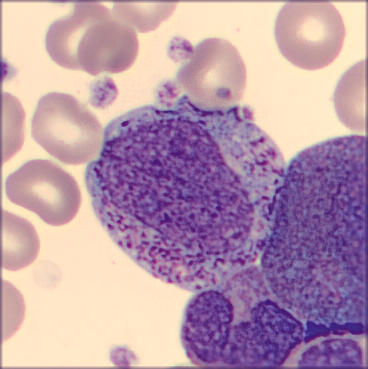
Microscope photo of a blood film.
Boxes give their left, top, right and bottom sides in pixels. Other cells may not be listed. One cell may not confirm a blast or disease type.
left=87, top=91, right=277, bottom=287: promyelocyte
left=255, top=118, right=352, bottom=318: promyelocyte